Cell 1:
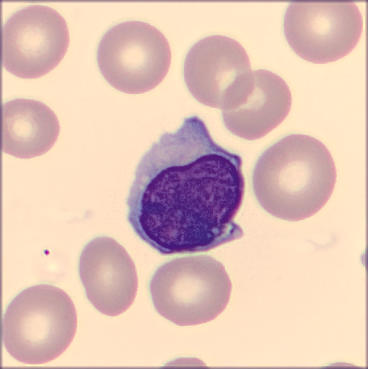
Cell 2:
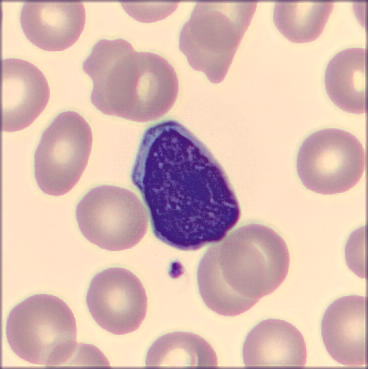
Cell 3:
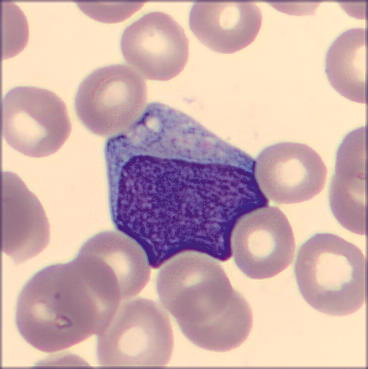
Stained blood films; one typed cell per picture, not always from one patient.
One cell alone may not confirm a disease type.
Cell 1: lymphocyte
Cell 2: chronic lymphocytic leukemia cell
Cell 3: myeloblast